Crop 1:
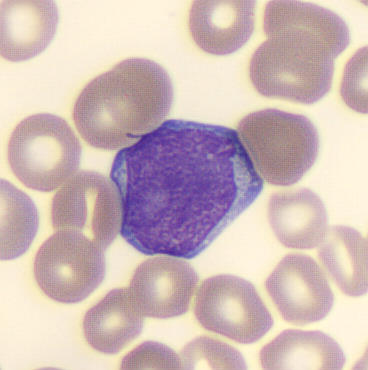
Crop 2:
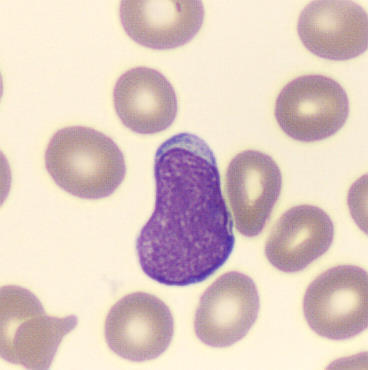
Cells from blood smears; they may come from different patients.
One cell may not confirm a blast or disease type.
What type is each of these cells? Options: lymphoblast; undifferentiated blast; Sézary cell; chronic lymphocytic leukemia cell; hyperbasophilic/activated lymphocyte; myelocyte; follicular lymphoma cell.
Crop 1: undifferentiated blast
Crop 2: lymphoblast